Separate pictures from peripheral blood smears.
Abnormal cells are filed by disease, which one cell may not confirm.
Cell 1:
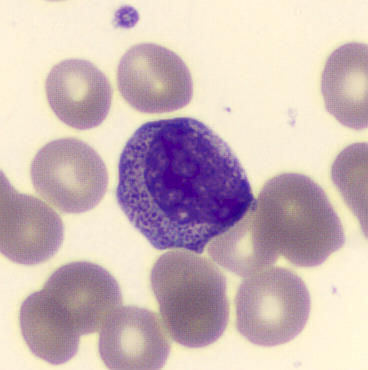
Myelocyte.
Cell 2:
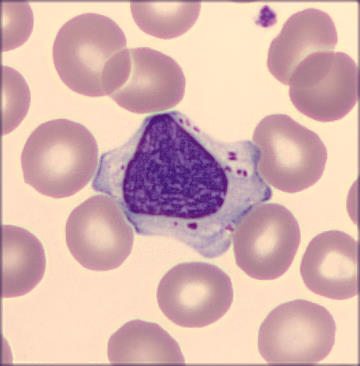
Large granular lymphocyte.
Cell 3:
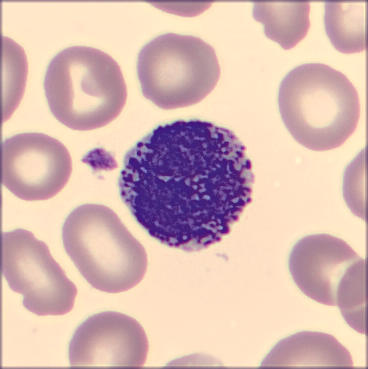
Basophil.
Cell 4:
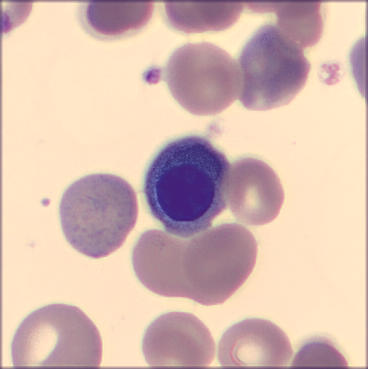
Erythroblast.
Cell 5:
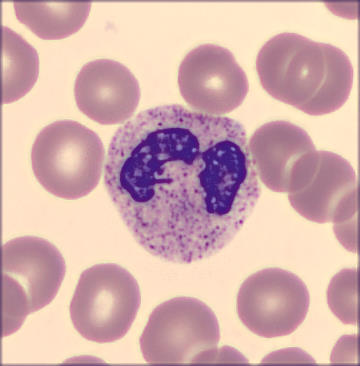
Neutrophil.
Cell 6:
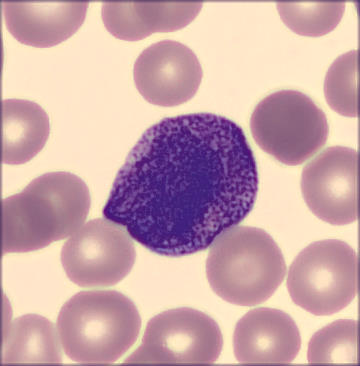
Acute promyelocytic leukemia (AML-M3) cell.
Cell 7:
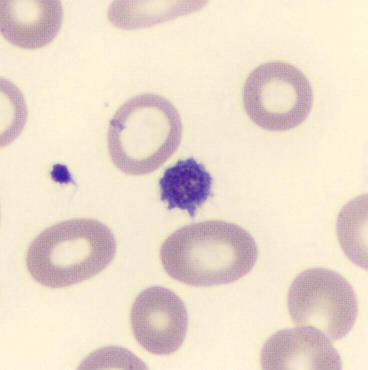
Giant platelet.
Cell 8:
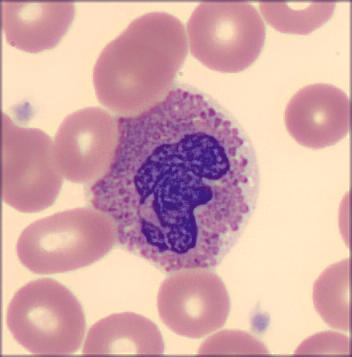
Eosinophil.